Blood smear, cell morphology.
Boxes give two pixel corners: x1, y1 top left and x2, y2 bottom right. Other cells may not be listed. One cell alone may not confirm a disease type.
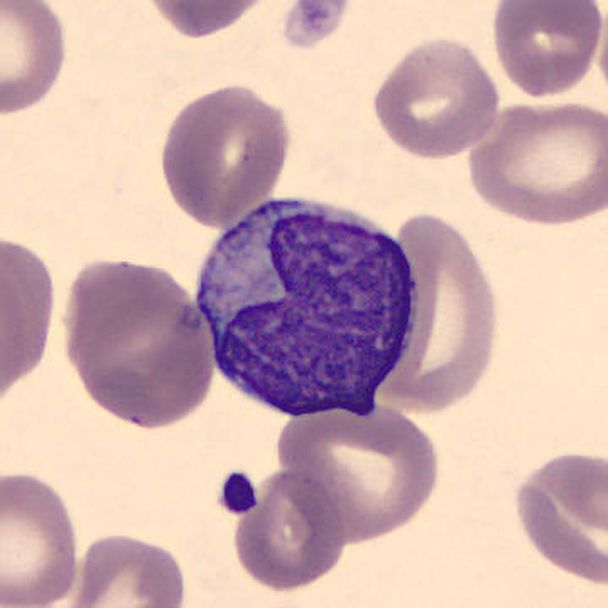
Lymphocyte: x1=195 y1=194 x2=423 y2=420